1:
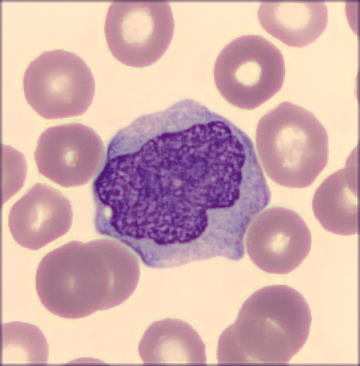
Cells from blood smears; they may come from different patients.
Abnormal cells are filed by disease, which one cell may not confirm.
Monocyte.
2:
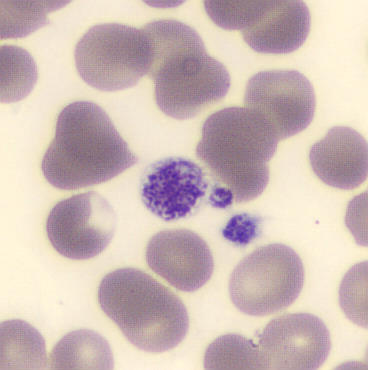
Giant platelet.
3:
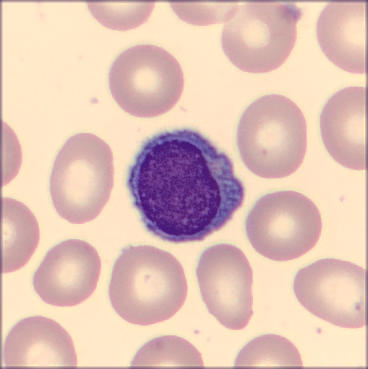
Lymphocyte.
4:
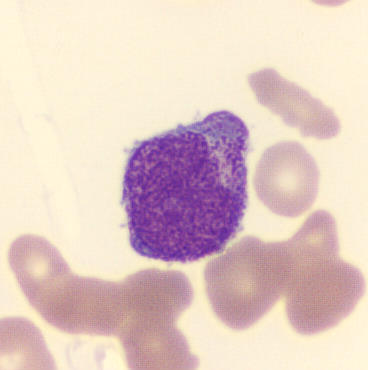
Acute promyelocytic leukemia (AML-M3) cell.